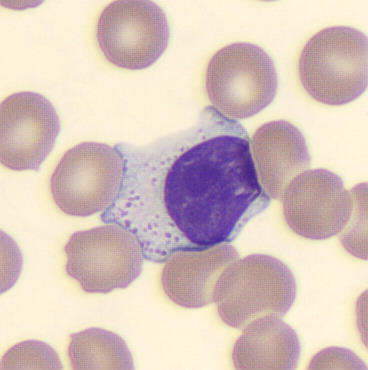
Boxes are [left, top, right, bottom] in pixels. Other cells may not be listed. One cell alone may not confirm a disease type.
Microscope photo of a blood film.
Large granular lymphocyte: [114, 108, 268, 265]